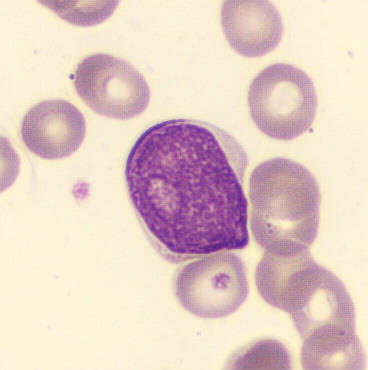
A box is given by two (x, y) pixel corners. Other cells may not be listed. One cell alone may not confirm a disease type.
Microscope photo of a blood film.
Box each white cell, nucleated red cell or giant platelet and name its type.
Lymphoblast: (123, 116)-(251, 266)